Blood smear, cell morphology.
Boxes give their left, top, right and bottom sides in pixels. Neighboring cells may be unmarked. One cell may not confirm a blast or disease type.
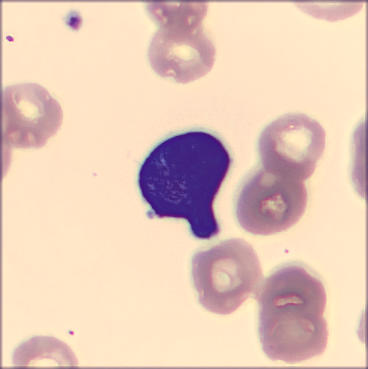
left=135, top=125, right=231, bottom=236: lymphoblast